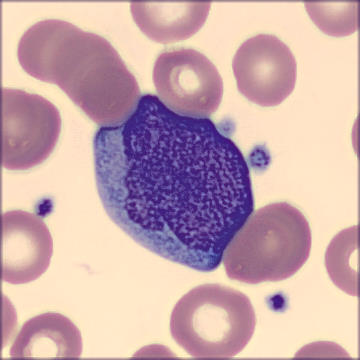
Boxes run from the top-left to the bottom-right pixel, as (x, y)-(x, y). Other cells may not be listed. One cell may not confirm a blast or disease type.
Microscope photo of a blood film.
(90, 94)-(257, 271): myeloblast